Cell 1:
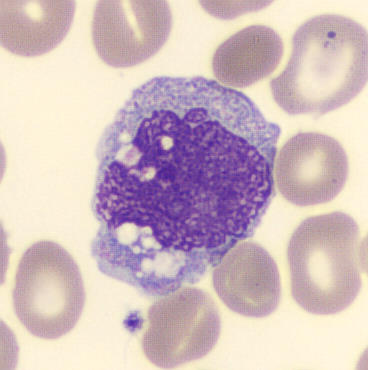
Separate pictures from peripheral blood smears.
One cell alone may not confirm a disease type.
Monocyte.
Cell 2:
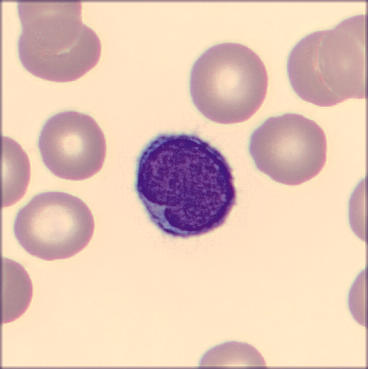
Chronic lymphocytic leukemia cell.
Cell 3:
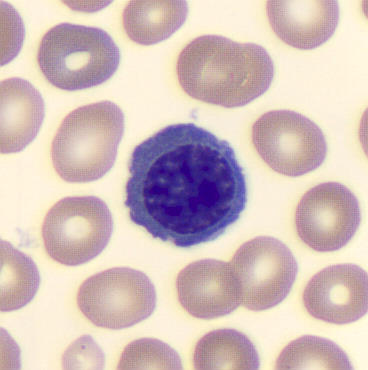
Erythroblast.